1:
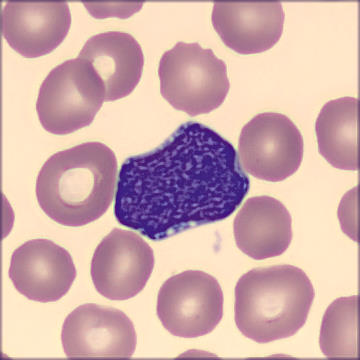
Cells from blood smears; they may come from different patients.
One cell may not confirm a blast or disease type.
Lymphoblast.
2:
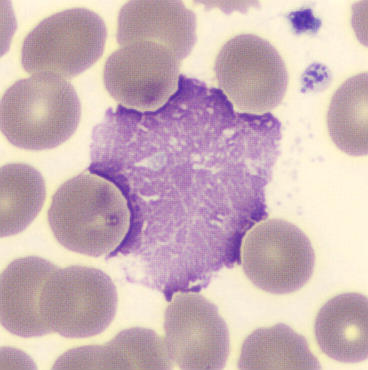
Lysed cell.